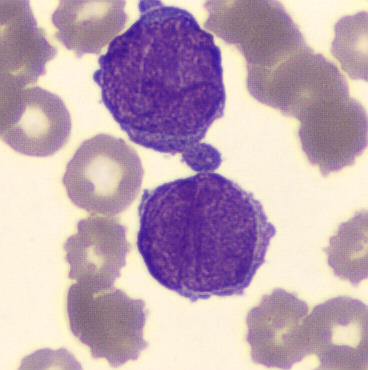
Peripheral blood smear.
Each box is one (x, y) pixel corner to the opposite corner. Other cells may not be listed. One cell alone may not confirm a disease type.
(92, 4) to (226, 155): acute promyelocytic leukemia (AML-M3) cell
(135, 171) to (276, 303): acute promyelocytic leukemia (AML-M3) cell